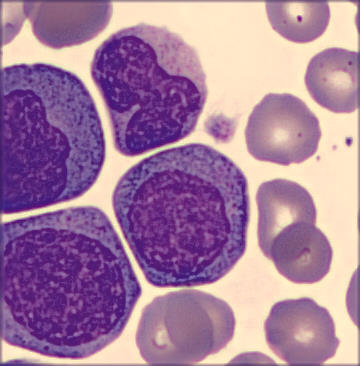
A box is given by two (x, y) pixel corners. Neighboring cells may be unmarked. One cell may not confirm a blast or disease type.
Stained blood film.
3 cells are marked: myelocyte (3).
Myelocyte: (0, 198)-(148, 340)
Myelocyte: (79, 28)-(223, 129)
Myelocyte: (111, 142)-(252, 289)